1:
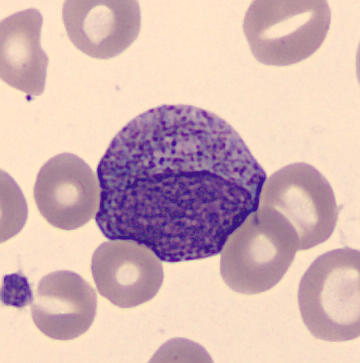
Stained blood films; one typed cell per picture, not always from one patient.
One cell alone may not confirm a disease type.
Promyelocyte.
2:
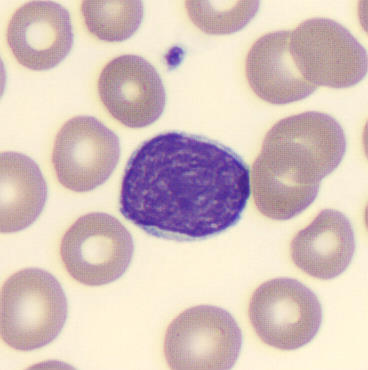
Chronic lymphocytic leukemia cell.